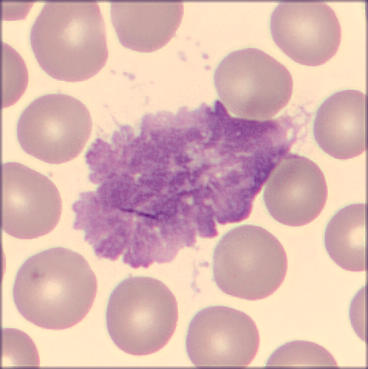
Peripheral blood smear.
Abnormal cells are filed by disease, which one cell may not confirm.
The cell is a lysed cell.